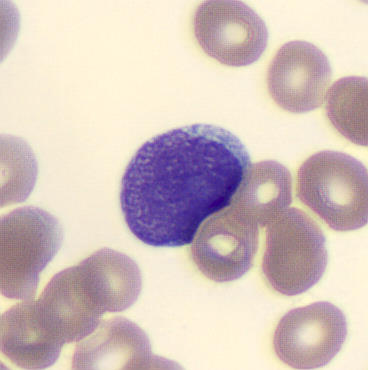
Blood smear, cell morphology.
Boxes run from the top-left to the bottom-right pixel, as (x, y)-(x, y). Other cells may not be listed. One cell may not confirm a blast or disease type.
Undifferentiated blast: (117, 119)-(251, 249)